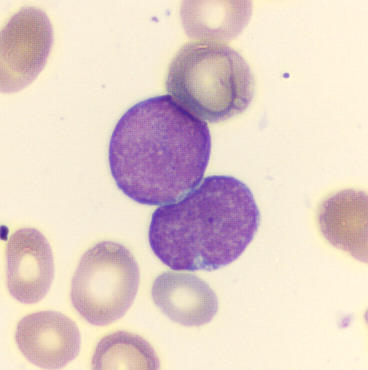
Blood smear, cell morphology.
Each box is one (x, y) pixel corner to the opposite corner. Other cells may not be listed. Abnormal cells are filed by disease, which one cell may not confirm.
(105, 91) to (211, 209): lymphoblast
(147, 172) to (262, 274): lymphoblast